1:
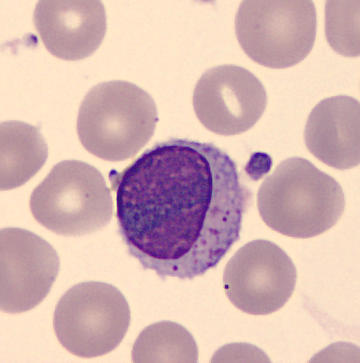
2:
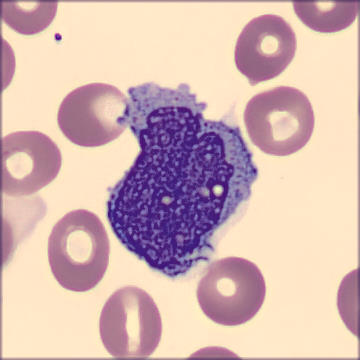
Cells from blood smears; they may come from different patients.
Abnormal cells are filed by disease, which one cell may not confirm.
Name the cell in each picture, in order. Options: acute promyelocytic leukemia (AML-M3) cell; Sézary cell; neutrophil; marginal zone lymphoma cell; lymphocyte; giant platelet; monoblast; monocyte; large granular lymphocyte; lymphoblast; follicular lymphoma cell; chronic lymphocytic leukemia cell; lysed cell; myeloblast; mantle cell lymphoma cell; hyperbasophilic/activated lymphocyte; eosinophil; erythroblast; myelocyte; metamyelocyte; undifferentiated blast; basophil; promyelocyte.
1: large granular lymphocyte
2: acute promyelocytic leukemia (AML-M3) cell